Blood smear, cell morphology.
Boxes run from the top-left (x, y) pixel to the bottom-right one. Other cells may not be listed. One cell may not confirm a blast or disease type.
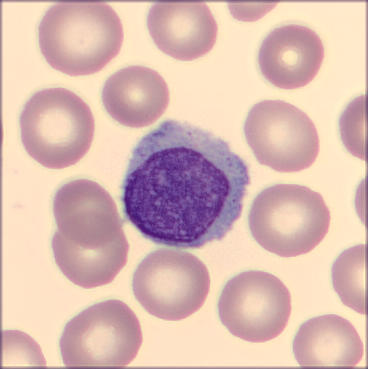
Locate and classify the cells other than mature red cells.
Lymphocyte: (119, 117) to (248, 251)